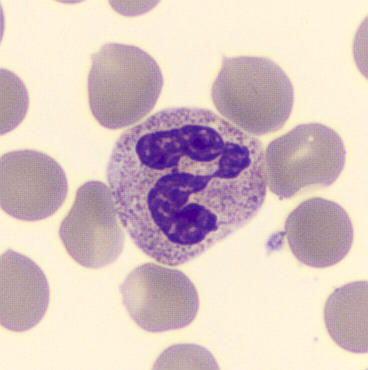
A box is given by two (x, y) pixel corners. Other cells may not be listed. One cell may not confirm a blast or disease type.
Stained blood film.
Neutrophil: (105, 104)-(268, 268)